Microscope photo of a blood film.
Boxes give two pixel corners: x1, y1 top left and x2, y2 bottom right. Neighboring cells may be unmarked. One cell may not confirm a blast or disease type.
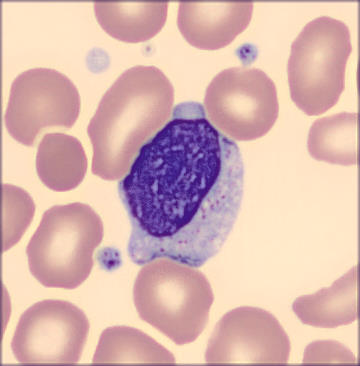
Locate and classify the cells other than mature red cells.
Lymphocyte: x1=118 y1=102 x2=247 y2=269